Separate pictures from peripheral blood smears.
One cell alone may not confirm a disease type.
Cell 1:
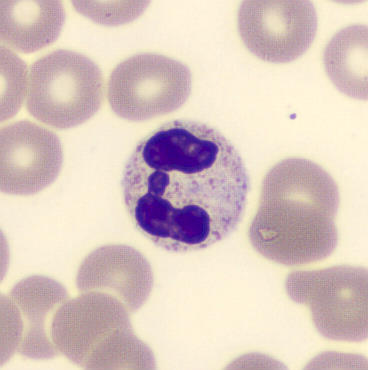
Neutrophil.
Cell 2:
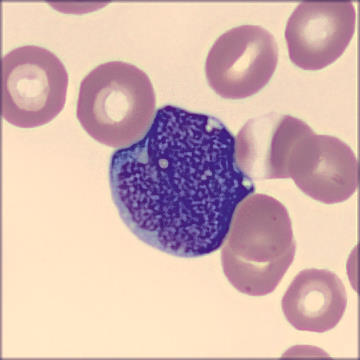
Undifferentiated blast.